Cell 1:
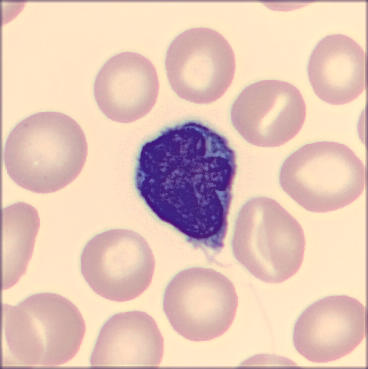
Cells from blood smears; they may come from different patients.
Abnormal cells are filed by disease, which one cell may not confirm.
Sézary cell.
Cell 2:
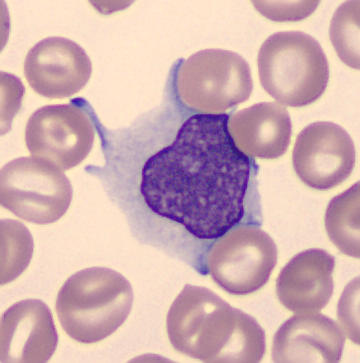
Hyperbasophilic/activated lymphocyte.